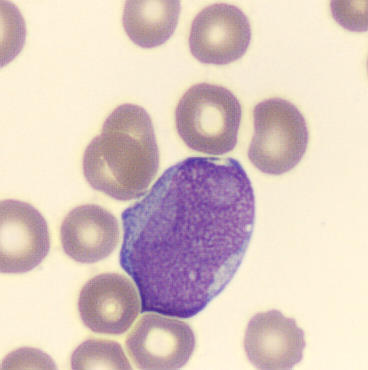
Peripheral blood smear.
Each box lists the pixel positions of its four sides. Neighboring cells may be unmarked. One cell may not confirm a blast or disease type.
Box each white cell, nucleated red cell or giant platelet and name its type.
Undifferentiated blast: left=117, top=152, right=260, bottom=320